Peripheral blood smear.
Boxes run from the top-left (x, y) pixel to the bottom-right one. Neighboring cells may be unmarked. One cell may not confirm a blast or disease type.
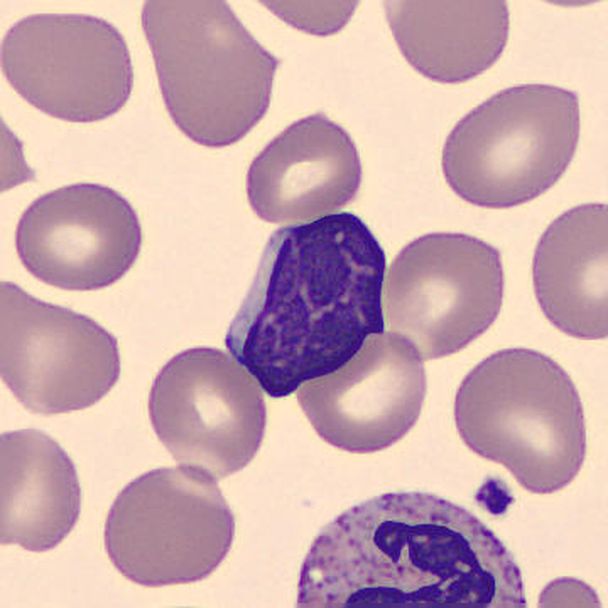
Chronic lymphocytic leukemia cell: (224, 207) to (387, 397)